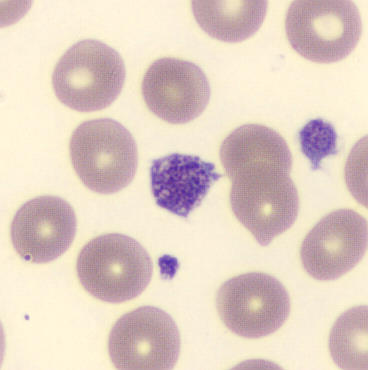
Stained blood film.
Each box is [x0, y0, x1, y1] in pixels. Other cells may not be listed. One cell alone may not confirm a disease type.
[146, 151, 219, 218]: giant platelet